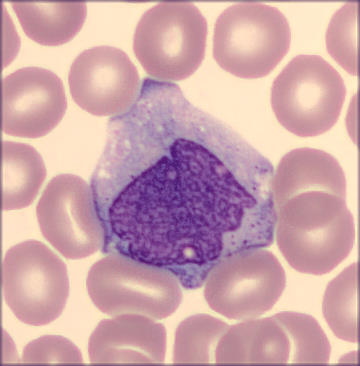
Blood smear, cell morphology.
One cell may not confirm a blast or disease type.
Monocyte.